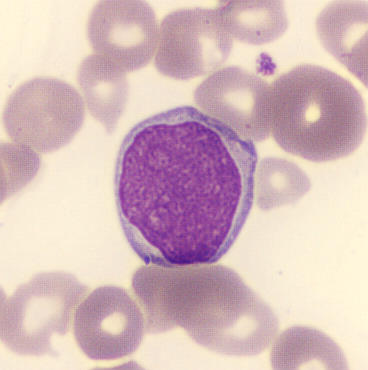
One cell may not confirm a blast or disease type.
Peripheral blood smear.
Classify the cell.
Myeloblast.